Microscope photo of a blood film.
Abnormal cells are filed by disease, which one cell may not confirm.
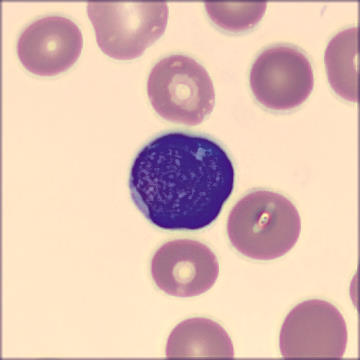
Cell type: lymphoblast.